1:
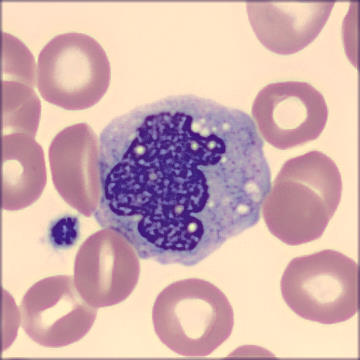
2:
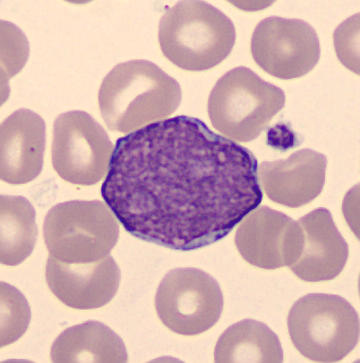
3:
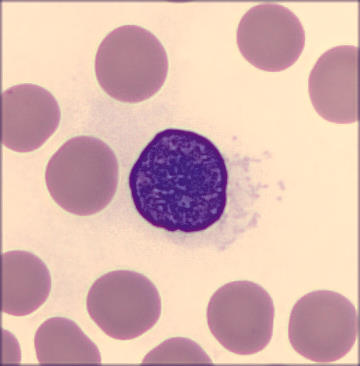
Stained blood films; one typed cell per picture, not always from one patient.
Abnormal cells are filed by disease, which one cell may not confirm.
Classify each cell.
1: monocyte
2: mantle cell lymphoma cell
3: lysed cell